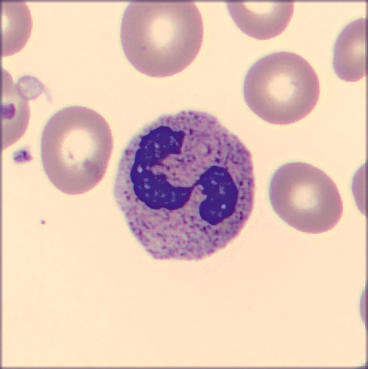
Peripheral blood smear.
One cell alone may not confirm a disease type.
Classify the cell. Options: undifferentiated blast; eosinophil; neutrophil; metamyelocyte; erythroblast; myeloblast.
Neutrophil.